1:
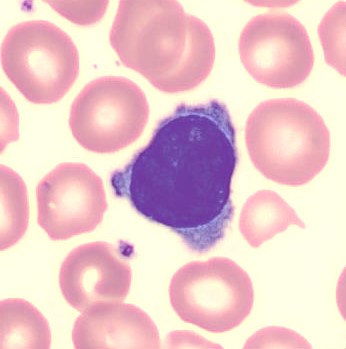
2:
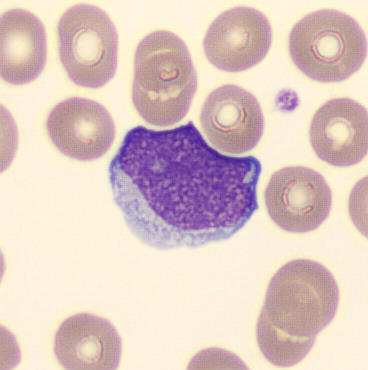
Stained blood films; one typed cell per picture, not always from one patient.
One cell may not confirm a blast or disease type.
1: Sézary cell
2: myeloblast